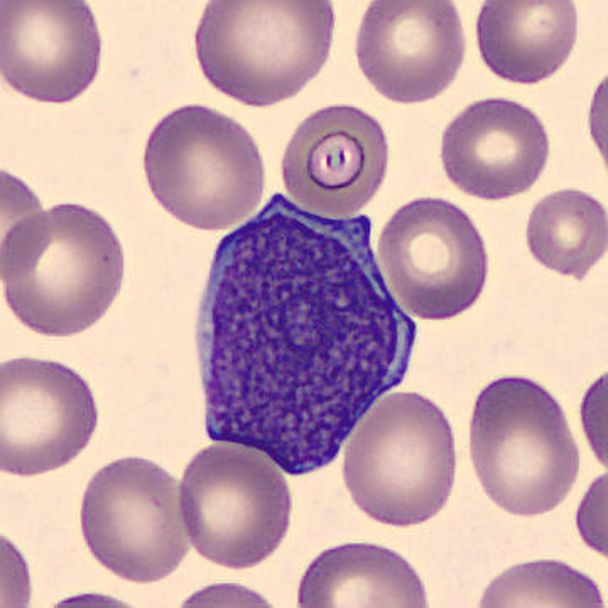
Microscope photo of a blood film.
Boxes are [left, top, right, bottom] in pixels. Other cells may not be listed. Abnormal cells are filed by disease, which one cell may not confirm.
Myeloblast: [188, 192, 409, 476]